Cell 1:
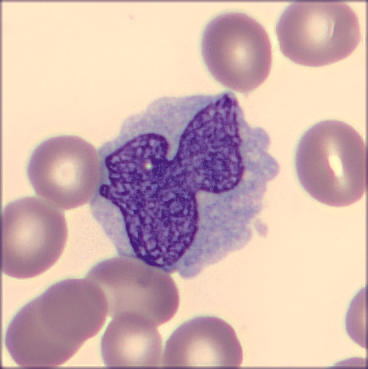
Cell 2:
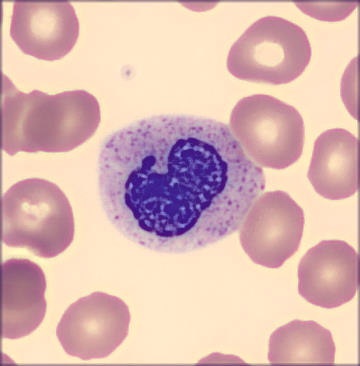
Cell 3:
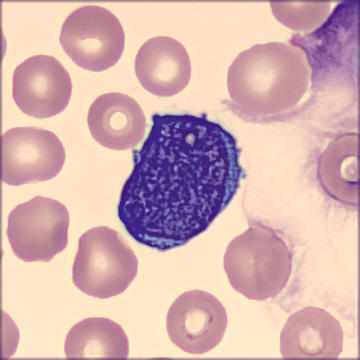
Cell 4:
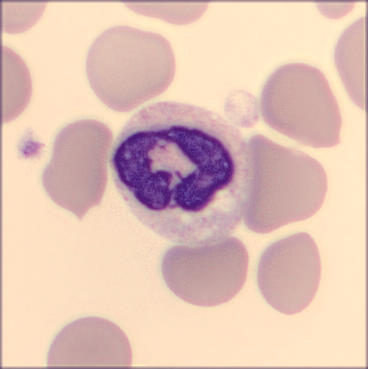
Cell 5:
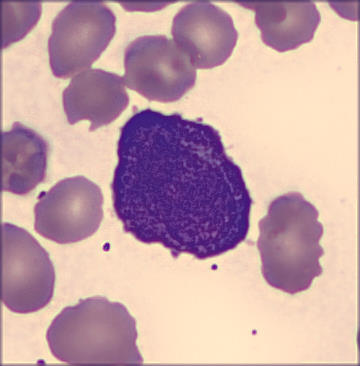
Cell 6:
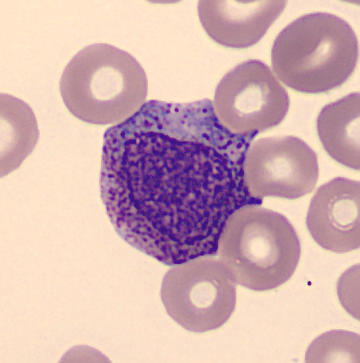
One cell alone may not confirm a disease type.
Cells from blood smears; they may come from different patients.
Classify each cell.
Cell 1: monocyte
Cell 2: neutrophil
Cell 3: lymphoblast
Cell 4: neutrophil
Cell 5: acute promyelocytic leukemia (AML-M3) cell
Cell 6: promyelocyte